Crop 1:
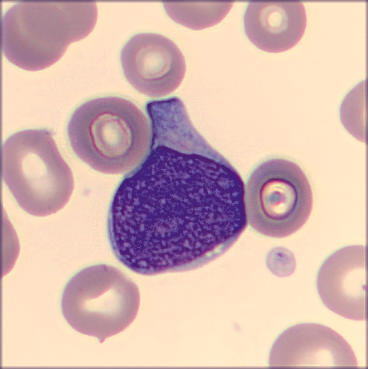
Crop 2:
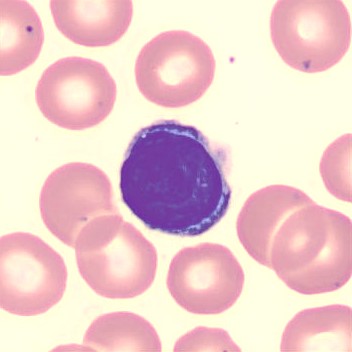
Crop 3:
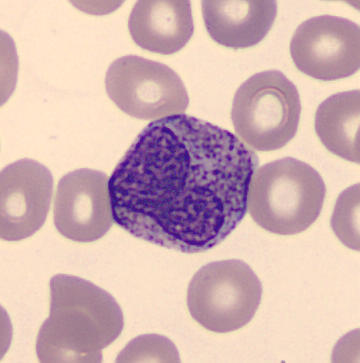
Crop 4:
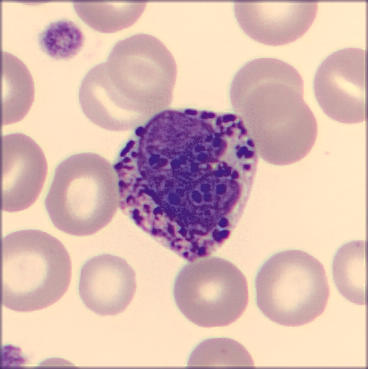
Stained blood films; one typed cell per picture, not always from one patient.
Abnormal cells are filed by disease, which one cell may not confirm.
Crop 1: myeloblast
Crop 2: Sézary cell
Crop 3: metamyelocyte
Crop 4: basophil